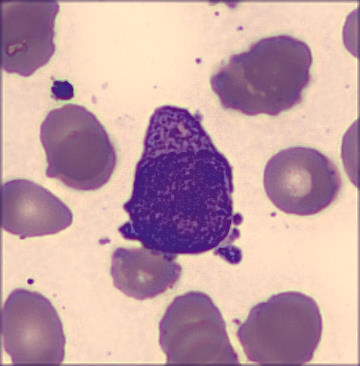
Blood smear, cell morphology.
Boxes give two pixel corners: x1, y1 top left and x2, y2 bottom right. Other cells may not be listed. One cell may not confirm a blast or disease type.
Acute promyelocytic leukemia (AML-M3) cell: x1=122 y1=102 x2=237 y2=256